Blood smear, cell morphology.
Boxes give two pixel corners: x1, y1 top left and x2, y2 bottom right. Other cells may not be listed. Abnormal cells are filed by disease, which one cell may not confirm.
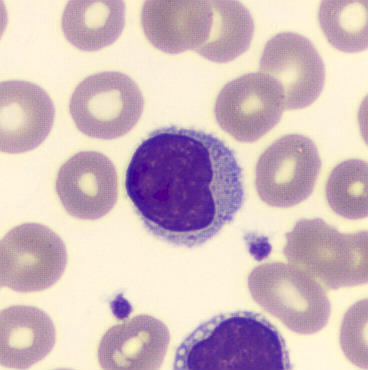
x1=123 y1=124 x2=246 y2=248: large granular lymphocyte